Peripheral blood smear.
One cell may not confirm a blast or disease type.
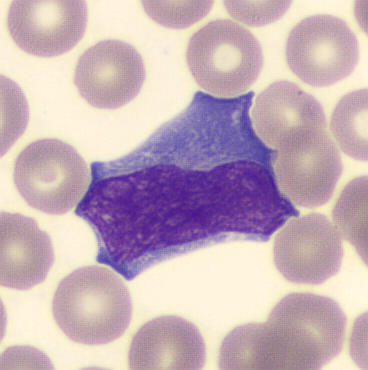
The cell is a hyperbasophilic/activated lymphocyte.